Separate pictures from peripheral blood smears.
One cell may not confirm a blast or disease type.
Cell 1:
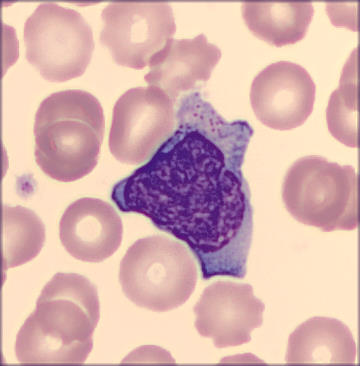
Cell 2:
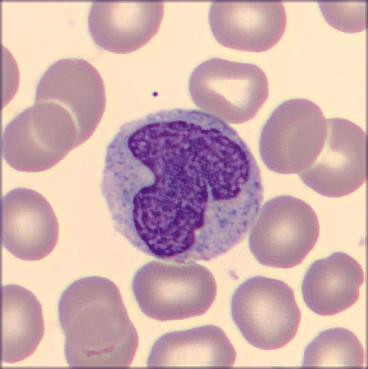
Cell 1: hyperbasophilic/activated lymphocyte
Cell 2: monocyte